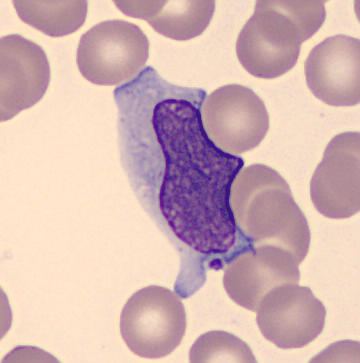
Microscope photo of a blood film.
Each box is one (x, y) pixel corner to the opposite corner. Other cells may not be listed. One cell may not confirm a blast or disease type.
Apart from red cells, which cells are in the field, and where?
Hyperbasophilic/activated lymphocyte: (111, 59) to (243, 302)